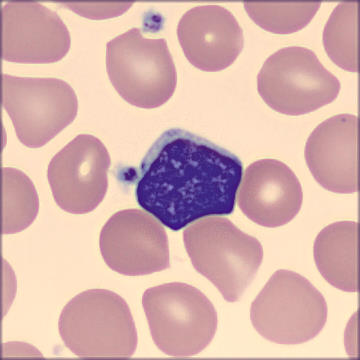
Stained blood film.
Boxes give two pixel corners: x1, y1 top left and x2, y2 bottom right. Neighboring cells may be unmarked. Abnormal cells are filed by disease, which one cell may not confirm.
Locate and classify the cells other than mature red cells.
Chronic lymphocytic leukemia cell: x1=135 y1=125 x2=243 y2=233